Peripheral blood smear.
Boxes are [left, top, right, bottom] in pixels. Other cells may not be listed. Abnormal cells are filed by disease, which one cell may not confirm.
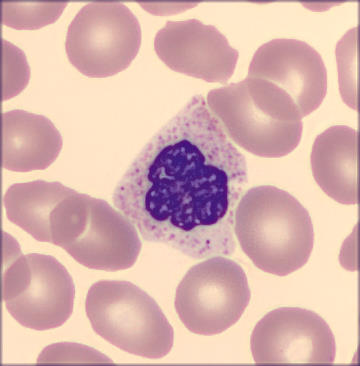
Neutrophil: [113, 98, 248, 260]